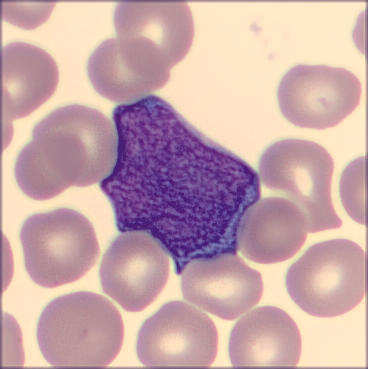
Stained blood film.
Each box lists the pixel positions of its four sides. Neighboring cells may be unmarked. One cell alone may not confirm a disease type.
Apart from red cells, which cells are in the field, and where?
Undifferentiated blast: left=99, top=93, right=259, bottom=274